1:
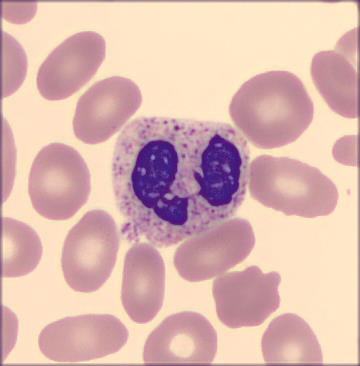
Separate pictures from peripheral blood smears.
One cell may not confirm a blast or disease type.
Neutrophil.
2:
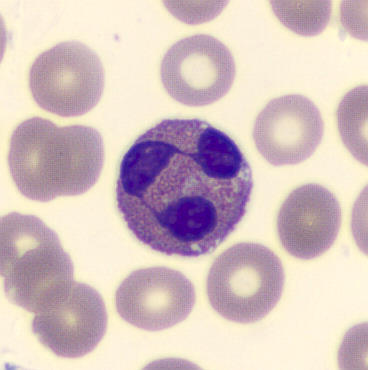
Eosinophil.
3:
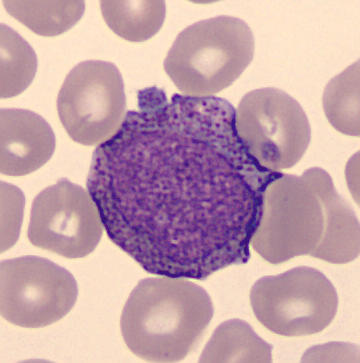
Promyelocyte.